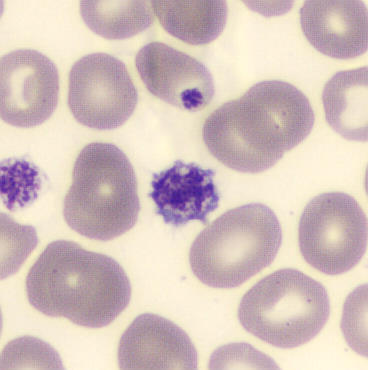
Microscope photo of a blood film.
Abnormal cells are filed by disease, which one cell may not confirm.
Giant platelet.